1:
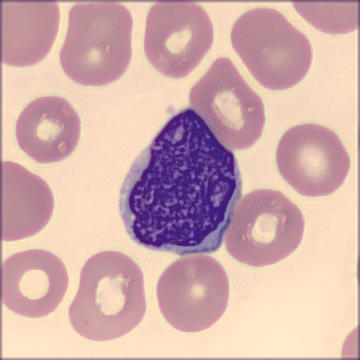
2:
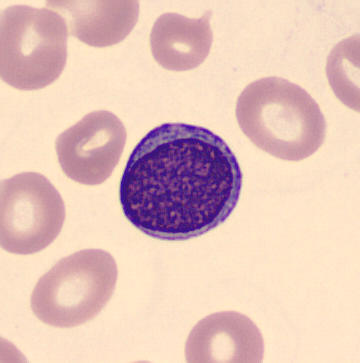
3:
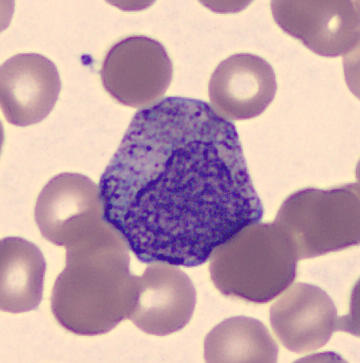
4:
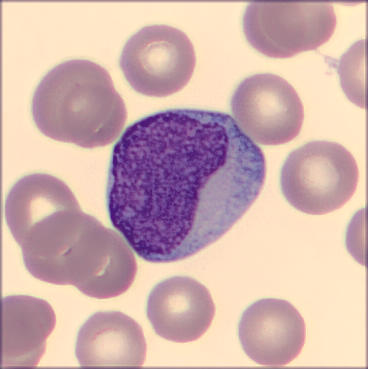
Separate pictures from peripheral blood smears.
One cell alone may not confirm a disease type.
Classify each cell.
1: undifferentiated blast
2: marginal zone lymphoma cell
3: promyelocyte
4: myeloblast